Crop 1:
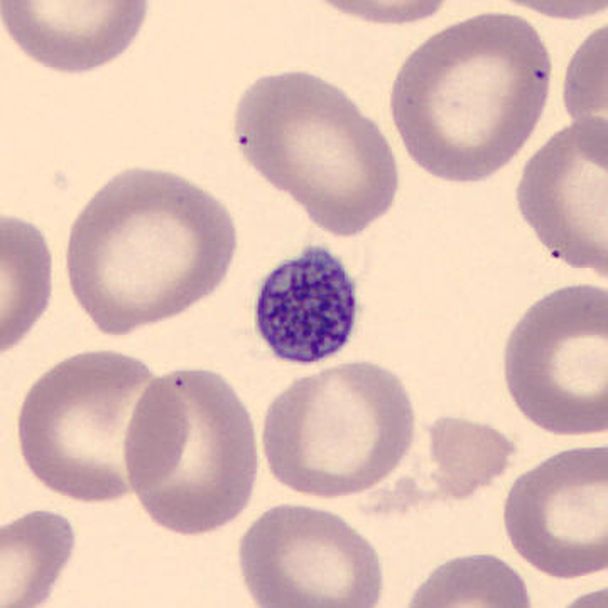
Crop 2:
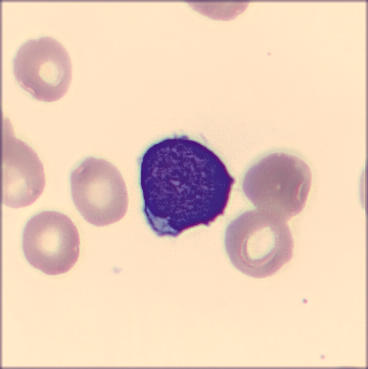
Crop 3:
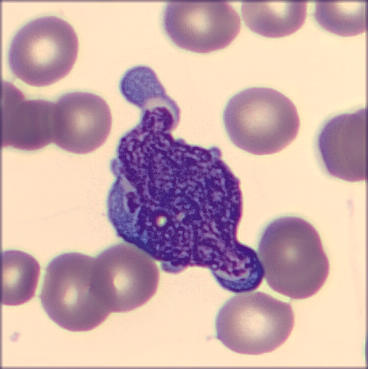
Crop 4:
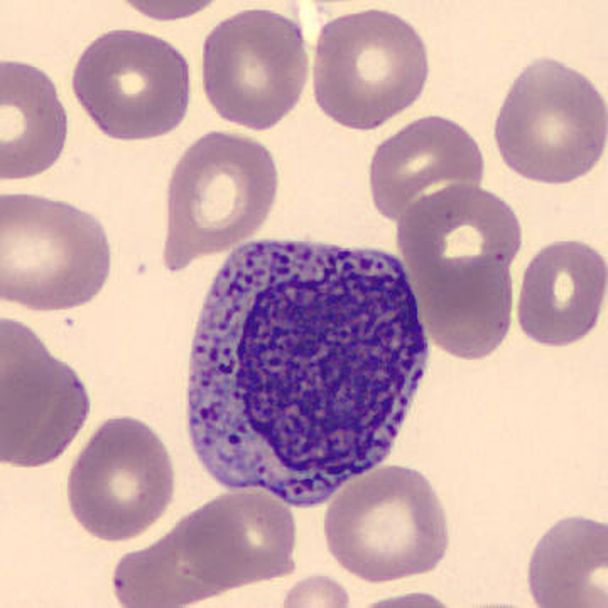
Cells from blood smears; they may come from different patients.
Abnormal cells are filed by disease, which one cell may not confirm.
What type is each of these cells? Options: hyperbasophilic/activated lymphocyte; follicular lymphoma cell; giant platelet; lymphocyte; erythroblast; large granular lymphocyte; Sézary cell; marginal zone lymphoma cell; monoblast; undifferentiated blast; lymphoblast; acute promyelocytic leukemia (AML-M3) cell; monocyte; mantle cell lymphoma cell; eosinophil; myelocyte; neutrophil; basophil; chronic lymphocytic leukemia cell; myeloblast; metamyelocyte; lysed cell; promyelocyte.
Crop 1: giant platelet
Crop 2: lymphoblast
Crop 3: lymphoblast
Crop 4: myelocyte